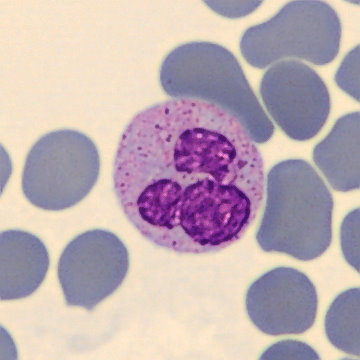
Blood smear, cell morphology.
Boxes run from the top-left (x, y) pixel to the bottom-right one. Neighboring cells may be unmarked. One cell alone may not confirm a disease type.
Neutrophil: (110, 96) to (267, 257)